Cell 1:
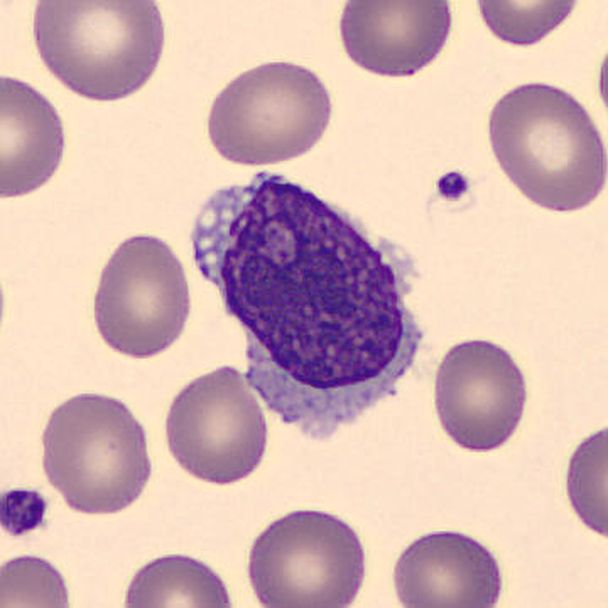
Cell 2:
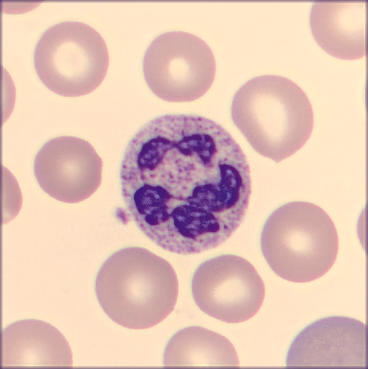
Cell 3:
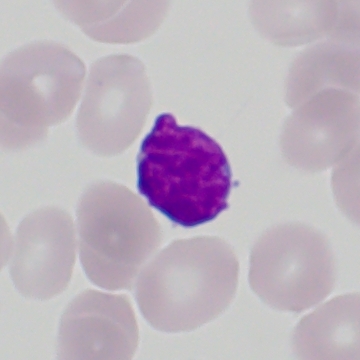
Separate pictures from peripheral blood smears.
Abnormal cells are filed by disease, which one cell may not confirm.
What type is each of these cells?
Cell 1: marginal zone lymphoma cell
Cell 2: neutrophil
Cell 3: follicular lymphoma cell